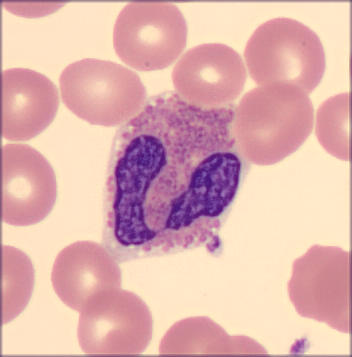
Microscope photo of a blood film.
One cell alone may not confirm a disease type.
Cell type: eosinophil.